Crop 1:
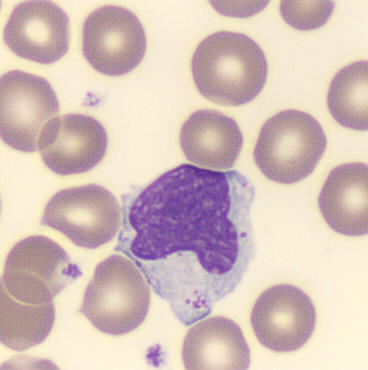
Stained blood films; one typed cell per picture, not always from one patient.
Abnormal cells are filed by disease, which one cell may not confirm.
Large granular lymphocyte.
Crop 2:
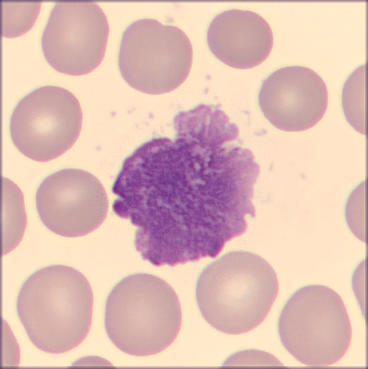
Lysed cell.
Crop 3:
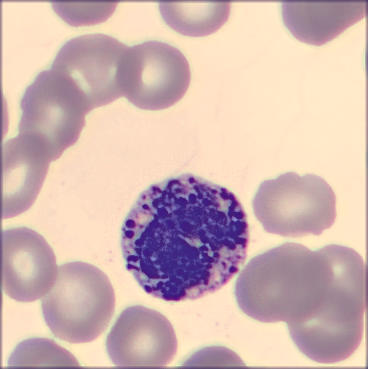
Basophil.